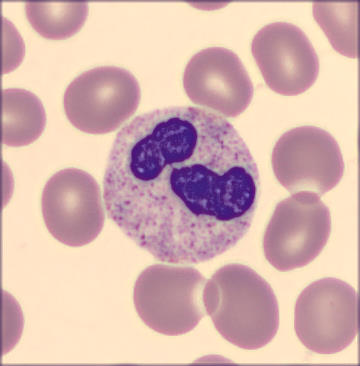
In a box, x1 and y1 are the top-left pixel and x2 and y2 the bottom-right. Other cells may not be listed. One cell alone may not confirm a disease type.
Blood smear, cell morphology.
Neutrophil: x1=101 y1=104 x2=259 y2=266